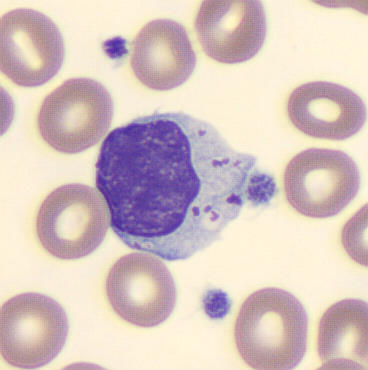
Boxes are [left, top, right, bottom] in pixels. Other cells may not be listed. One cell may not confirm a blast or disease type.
Stained blood film.
[90, 109, 255, 262]: large granular lymphocyte